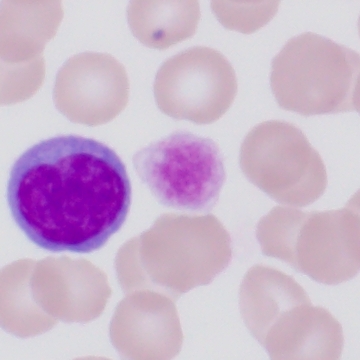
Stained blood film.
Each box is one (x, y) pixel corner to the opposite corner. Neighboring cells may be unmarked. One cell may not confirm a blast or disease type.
(0, 123) to (130, 241): lymphocyte
(132, 129) to (227, 211): giant platelet